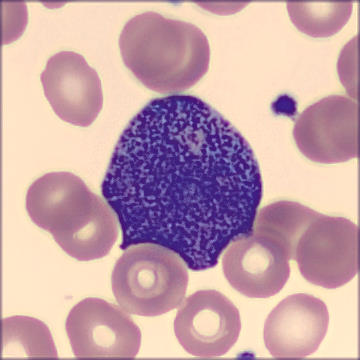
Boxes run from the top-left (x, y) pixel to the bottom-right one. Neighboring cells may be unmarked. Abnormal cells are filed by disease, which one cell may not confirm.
Peripheral blood smear.
(99, 93) to (264, 270): promyelocyte